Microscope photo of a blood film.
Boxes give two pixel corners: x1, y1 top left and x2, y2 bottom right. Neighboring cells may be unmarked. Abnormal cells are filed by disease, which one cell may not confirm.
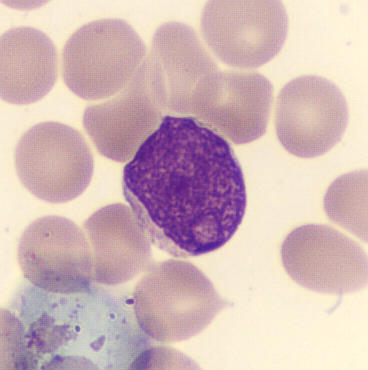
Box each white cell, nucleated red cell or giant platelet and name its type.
Undifferentiated blast: x1=115 y1=114 x2=243 y2=258